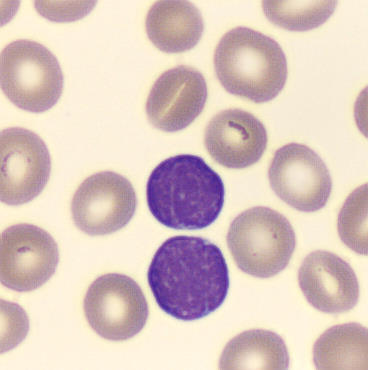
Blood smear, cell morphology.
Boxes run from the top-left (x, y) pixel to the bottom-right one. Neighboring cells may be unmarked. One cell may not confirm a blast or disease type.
(142, 151) to (227, 232): follicular lymphoma cell
(145, 231) to (233, 321): follicular lymphoma cell